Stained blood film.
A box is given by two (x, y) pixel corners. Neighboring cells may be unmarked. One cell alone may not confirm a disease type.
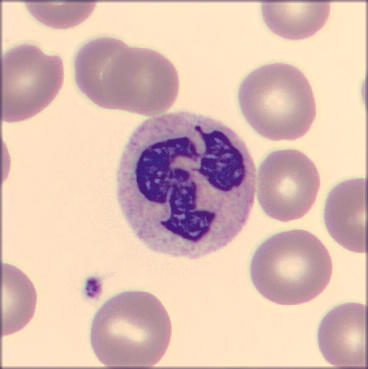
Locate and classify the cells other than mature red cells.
Neutrophil: (115, 109)-(258, 261)